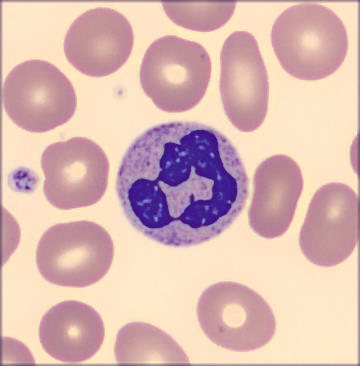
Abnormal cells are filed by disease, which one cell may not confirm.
Peripheral blood smear.
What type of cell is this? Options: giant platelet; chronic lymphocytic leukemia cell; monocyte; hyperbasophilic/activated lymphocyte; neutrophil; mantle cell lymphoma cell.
This is a neutrophil.